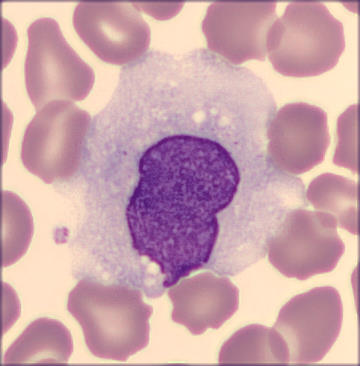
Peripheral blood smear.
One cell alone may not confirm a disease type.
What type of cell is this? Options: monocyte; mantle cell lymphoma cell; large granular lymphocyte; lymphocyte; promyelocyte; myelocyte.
This is a monocyte.